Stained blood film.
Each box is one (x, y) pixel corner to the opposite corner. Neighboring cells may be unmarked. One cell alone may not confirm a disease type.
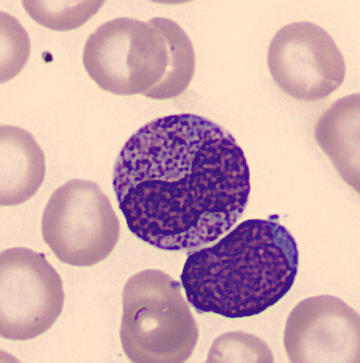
(109, 113) to (252, 255): metamyelocyte